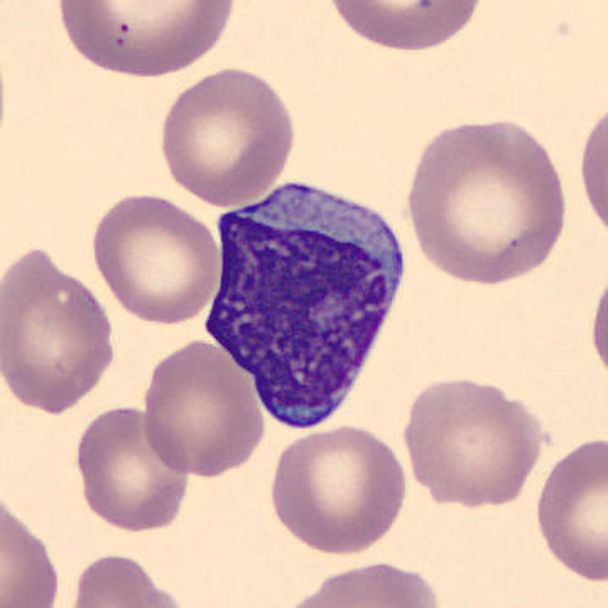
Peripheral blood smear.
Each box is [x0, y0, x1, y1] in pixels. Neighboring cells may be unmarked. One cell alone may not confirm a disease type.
[203, 176, 408, 424]: lymphocyte